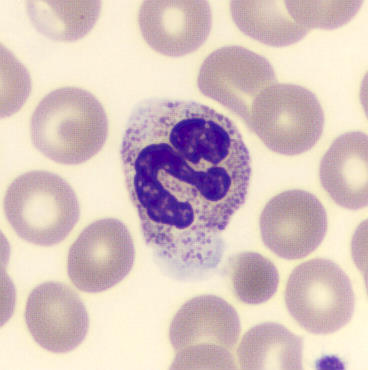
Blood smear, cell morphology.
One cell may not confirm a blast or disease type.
The cell is a neutrophil.